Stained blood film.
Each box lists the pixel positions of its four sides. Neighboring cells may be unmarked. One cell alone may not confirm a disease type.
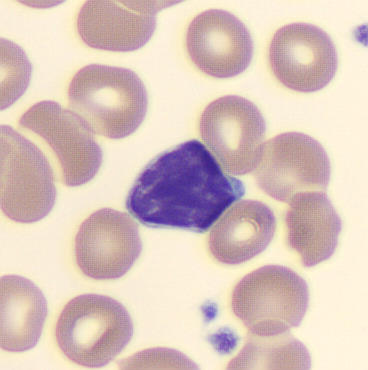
Chronic lymphocytic leukemia cell: left=123, top=137, right=242, bottom=234